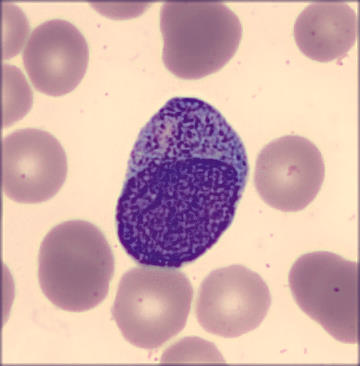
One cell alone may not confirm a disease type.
Peripheral blood smear.
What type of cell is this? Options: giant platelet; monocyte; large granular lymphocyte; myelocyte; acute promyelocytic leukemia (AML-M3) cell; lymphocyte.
The cell is an acute promyelocytic leukemia (AML-M3) cell.